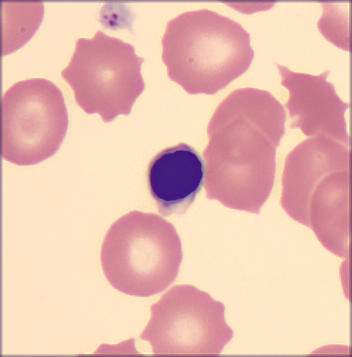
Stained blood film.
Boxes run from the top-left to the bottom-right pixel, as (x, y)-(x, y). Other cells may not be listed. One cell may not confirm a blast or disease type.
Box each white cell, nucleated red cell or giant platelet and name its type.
Erythroblast: (144, 143)-(206, 216)